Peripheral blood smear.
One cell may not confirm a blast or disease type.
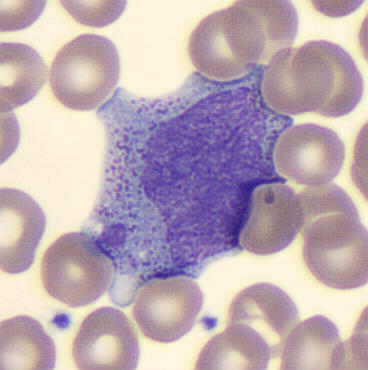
Cell type: promyelocyte.